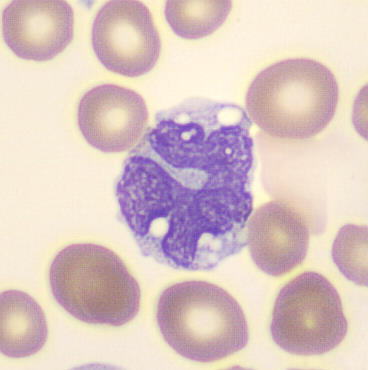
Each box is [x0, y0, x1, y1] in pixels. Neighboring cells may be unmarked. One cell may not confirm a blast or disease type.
Microscope photo of a blood film.
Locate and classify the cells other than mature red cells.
Monocyte: [113, 98, 260, 274]